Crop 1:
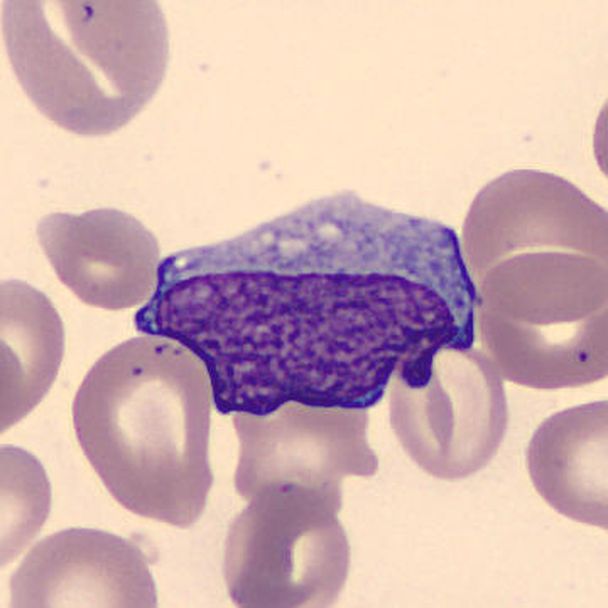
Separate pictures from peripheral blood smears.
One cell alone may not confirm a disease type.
Myeloblast.
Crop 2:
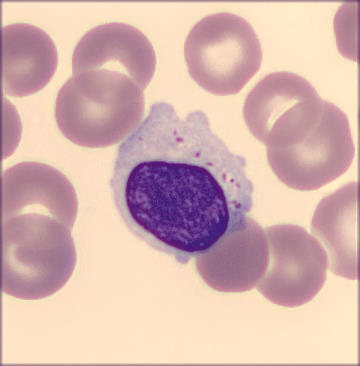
Large granular lymphocyte.
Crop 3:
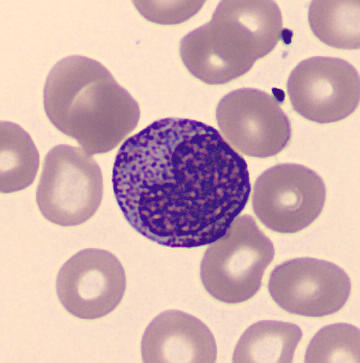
Metamyelocyte.